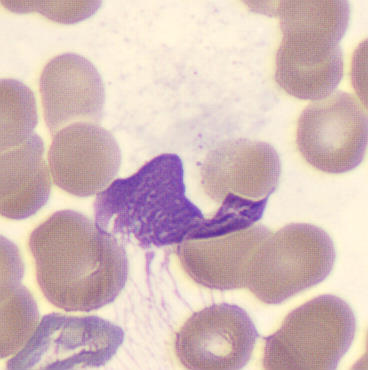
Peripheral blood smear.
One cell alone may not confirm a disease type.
Lysed cell.